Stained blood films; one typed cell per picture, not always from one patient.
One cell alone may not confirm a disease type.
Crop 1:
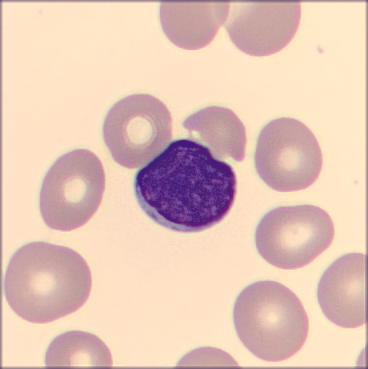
Chronic lymphocytic leukemia cell.
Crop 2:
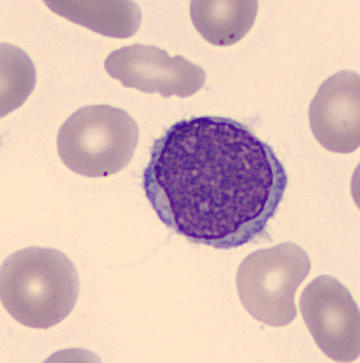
Mantle cell lymphoma cell.